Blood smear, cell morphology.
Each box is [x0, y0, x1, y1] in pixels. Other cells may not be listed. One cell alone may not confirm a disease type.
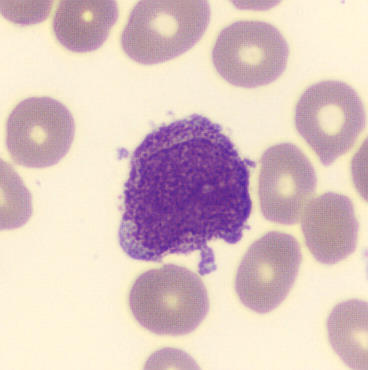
Acute promyelocytic leukemia (AML-M3) cell: [114, 113, 255, 262]